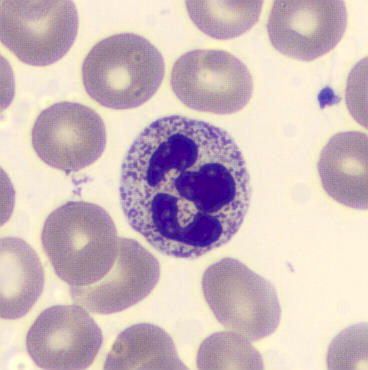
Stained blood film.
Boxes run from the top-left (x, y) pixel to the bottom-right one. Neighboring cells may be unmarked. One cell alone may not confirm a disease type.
Neutrophil: (115, 113) to (255, 262)